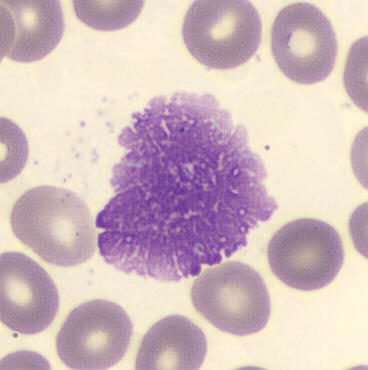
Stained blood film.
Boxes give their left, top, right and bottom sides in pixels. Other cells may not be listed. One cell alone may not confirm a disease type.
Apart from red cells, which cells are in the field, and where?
Lysed cell: left=95, top=91, right=274, bottom=286